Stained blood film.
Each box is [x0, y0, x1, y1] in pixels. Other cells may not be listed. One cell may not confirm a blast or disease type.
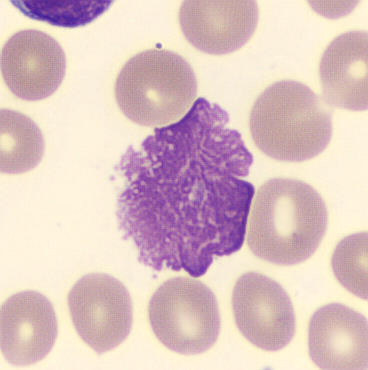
Lysed cell: [112, 99, 258, 278]